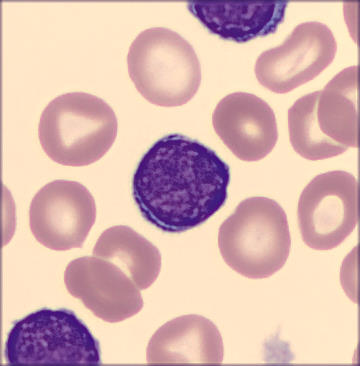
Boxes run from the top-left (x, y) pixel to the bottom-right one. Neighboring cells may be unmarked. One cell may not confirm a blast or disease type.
Blood smear, cell morphology.
Chronic lymphocytic leukemia cell: (131, 132) to (229, 233)